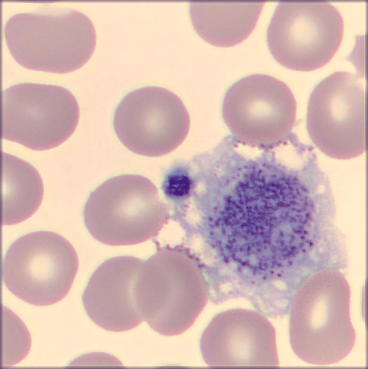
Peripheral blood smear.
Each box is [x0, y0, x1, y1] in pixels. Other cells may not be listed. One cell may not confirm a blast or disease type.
Giant platelet: [166, 130, 336, 316]